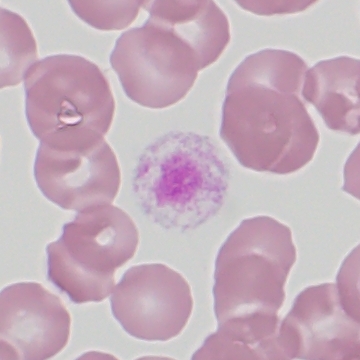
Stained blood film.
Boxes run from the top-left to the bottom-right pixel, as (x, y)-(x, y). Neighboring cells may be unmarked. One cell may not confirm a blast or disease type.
(129, 125)-(233, 237): giant platelet